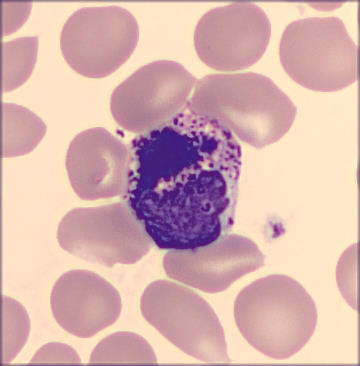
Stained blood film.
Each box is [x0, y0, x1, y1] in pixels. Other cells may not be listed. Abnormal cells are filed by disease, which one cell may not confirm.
Basophil: [122, 100, 243, 252]